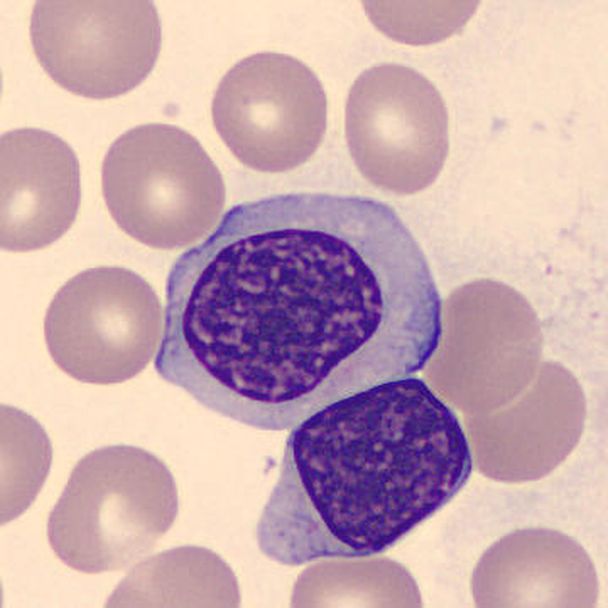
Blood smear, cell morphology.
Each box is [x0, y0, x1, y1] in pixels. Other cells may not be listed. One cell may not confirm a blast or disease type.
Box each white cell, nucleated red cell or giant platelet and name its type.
Marginal zone lymphoma cell: [154, 190, 442, 432]
Marginal zone lymphoma cell: [260, 376, 474, 560]